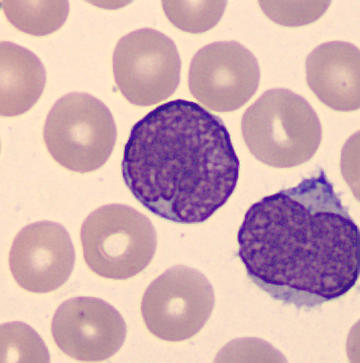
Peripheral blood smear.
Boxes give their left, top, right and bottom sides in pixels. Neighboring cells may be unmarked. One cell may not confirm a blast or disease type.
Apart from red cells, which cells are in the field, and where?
Mantle cell lymphoma cell: left=121, top=97, right=240, bottom=225
Mantle cell lymphoma cell: left=235, top=170, right=358, bottom=309